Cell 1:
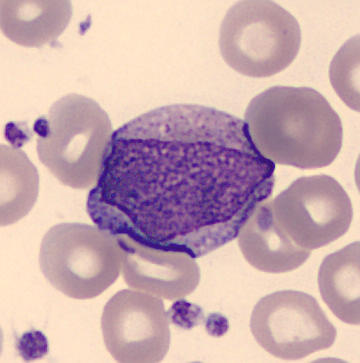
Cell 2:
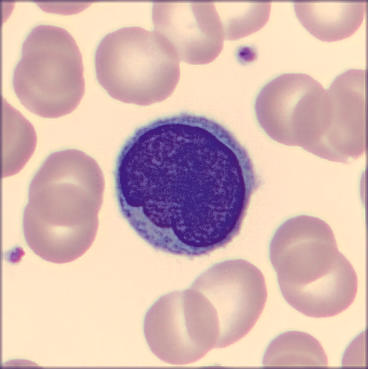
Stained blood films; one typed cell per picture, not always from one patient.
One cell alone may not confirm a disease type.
Cell 1: myelocyte
Cell 2: Sézary cell